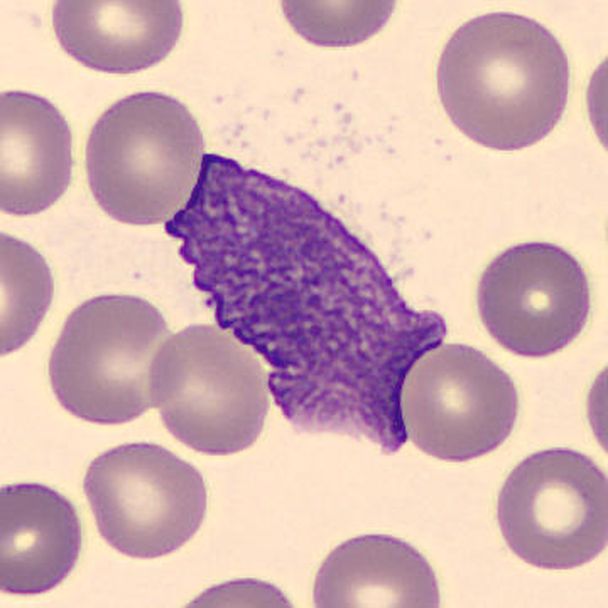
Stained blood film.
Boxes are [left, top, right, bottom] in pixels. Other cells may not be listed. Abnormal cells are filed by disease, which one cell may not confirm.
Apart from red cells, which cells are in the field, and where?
Lysed cell: [166, 156, 446, 452]